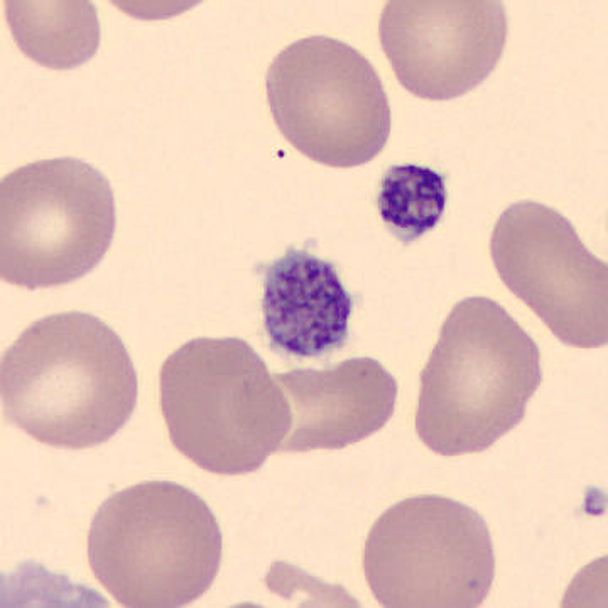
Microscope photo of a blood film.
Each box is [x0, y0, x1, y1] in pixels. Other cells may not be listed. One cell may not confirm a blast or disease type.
Giant platelet: [257, 249, 356, 364]